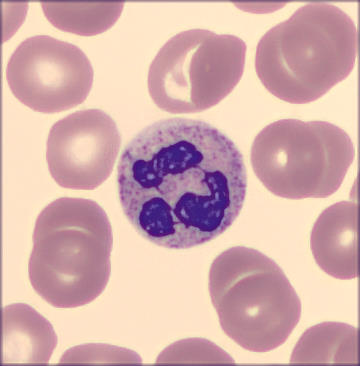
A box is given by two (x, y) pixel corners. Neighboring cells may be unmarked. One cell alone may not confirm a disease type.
Blood smear, cell morphology.
(116, 117)-(249, 251): neutrophil